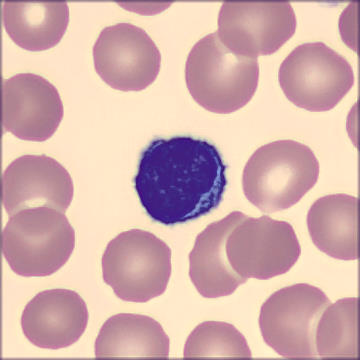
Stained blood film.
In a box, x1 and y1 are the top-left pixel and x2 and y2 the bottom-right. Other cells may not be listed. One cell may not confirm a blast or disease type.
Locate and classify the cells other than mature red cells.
Chronic lymphocytic leukemia cell: x1=133 y1=131 x2=229 y2=225